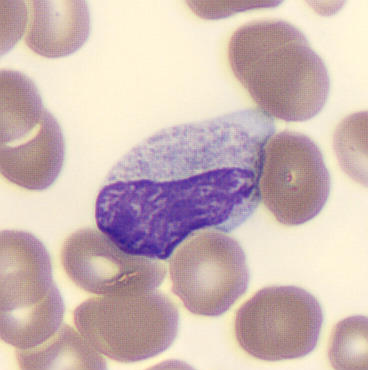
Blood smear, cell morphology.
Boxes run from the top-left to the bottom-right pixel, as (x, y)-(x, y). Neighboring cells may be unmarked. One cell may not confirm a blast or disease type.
Metamyelocyte: (92, 111)-(270, 263)